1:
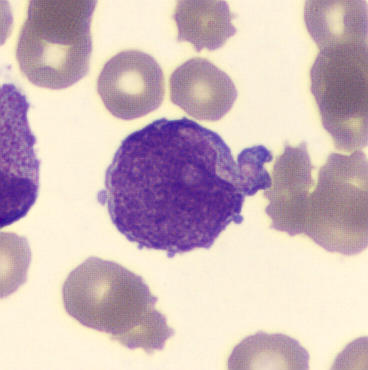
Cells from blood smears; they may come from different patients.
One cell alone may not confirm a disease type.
Acute promyelocytic leukemia (AML-M3) cell.
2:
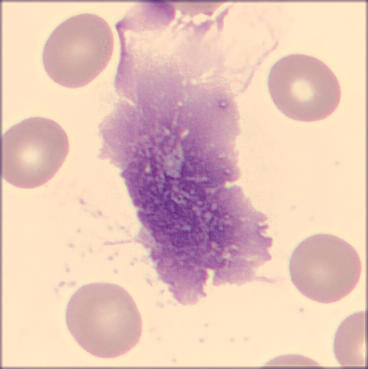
Lysed cell.
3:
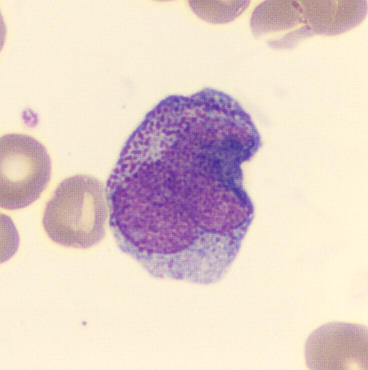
Acute promyelocytic leukemia (AML-M3) cell.
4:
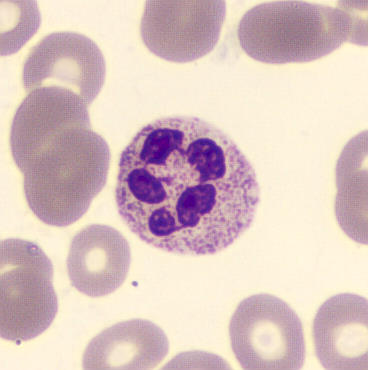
Neutrophil.
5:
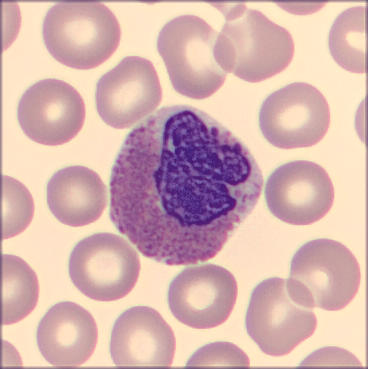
Eosinophil.
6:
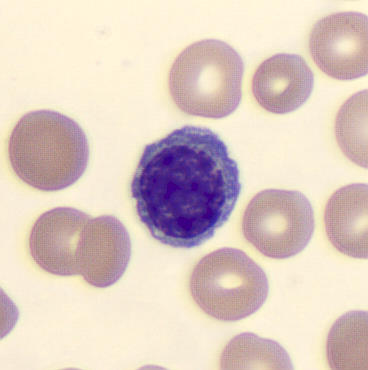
Erythroblast.